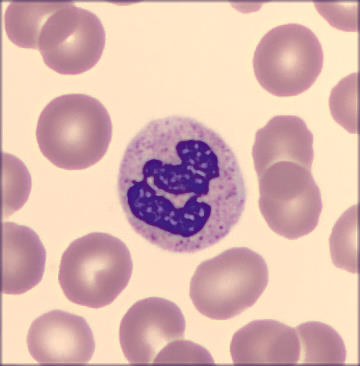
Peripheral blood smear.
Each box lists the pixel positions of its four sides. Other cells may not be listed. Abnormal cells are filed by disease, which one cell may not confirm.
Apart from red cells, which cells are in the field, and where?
Neutrophil: left=116, top=115, right=248, bottom=257